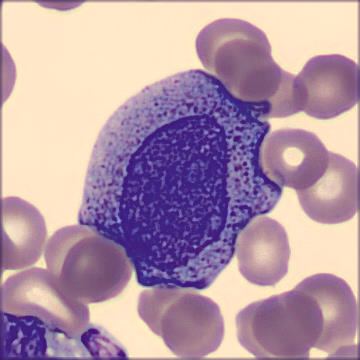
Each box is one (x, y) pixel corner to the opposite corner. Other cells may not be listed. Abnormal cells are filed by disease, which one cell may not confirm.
Microscope photo of a blood film.
Acute promyelocytic leukemia (AML-M3) cell: (81, 67) to (279, 290)